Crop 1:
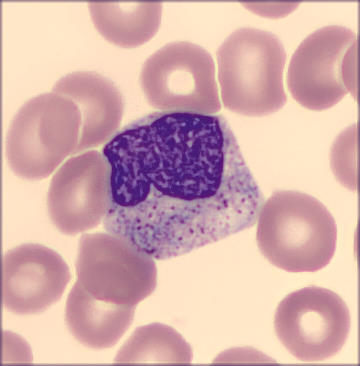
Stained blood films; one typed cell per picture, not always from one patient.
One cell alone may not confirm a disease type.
Metamyelocyte.
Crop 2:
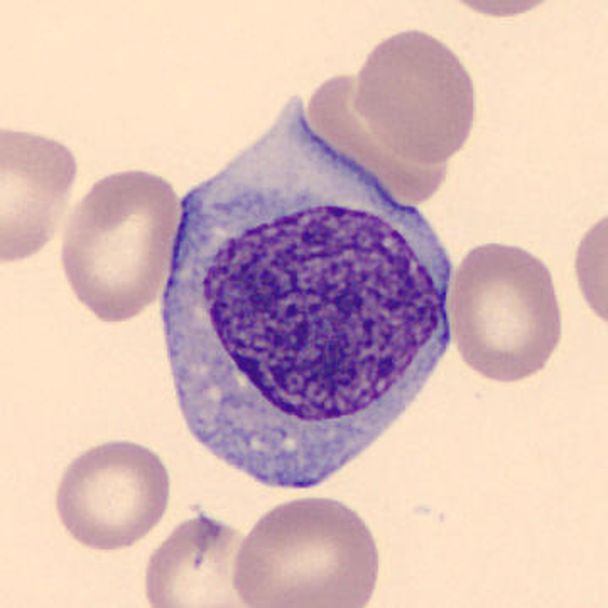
Myeloblast.
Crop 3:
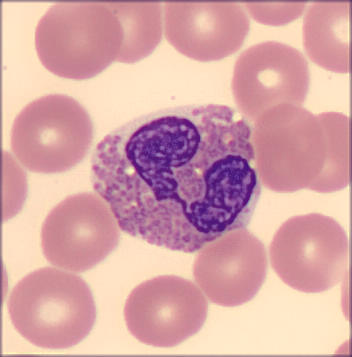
Eosinophil.
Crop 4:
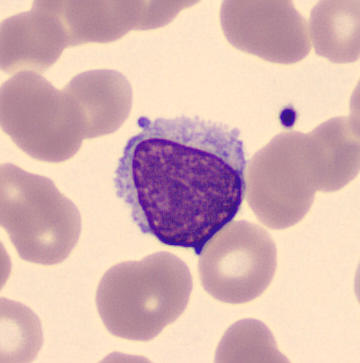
Marginal zone lymphoma cell.